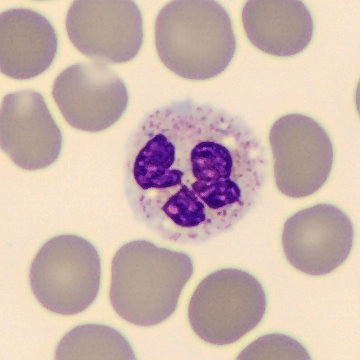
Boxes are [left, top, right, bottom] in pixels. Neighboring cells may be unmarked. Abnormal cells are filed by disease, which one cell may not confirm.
Microscope photo of a blood film.
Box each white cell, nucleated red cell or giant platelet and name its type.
Neutrophil: [120, 97, 264, 247]